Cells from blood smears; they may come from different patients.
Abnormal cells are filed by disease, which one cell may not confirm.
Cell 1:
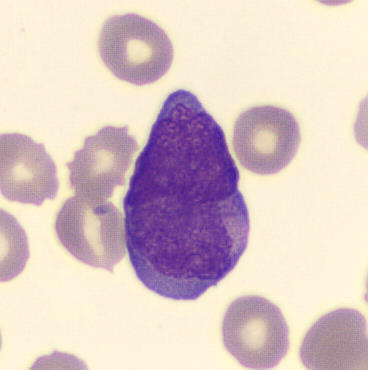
Acute promyelocytic leukemia (AML-M3) cell.
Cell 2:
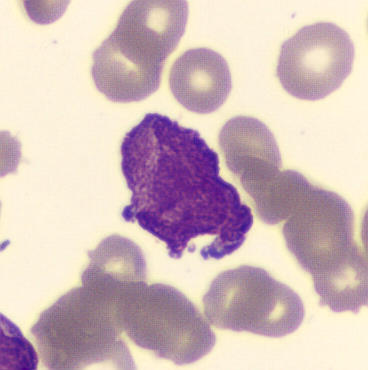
Acute promyelocytic leukemia (AML-M3) cell.